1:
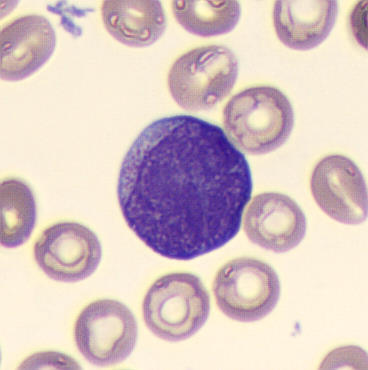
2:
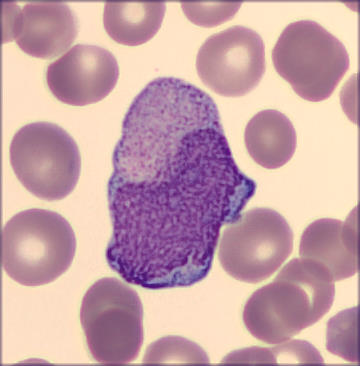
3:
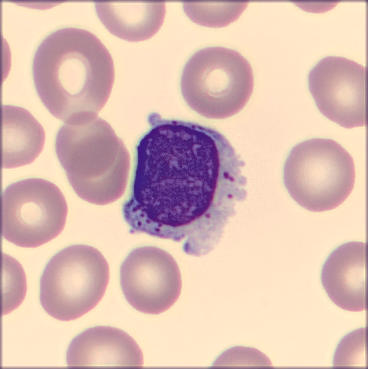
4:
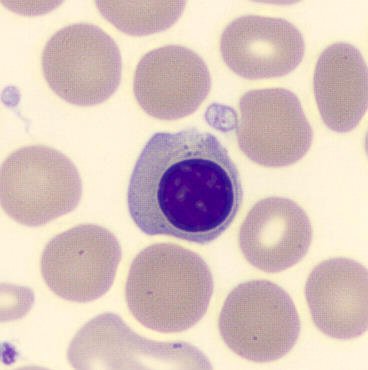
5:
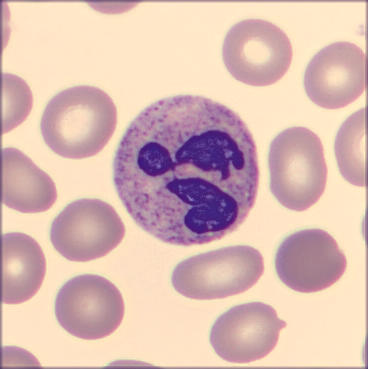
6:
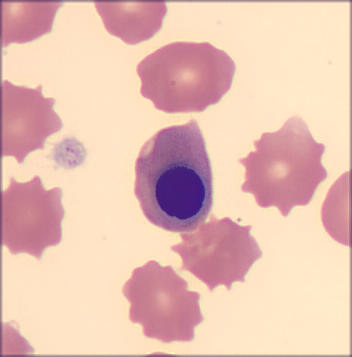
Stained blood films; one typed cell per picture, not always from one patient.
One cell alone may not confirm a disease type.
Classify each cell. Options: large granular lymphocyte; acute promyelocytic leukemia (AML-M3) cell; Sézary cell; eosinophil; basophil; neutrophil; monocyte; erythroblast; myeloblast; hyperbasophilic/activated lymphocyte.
1: acute promyelocytic leukemia (AML-M3) cell
2: myeloblast
3: large granular lymphocyte
4: erythroblast
5: neutrophil
6: erythroblast